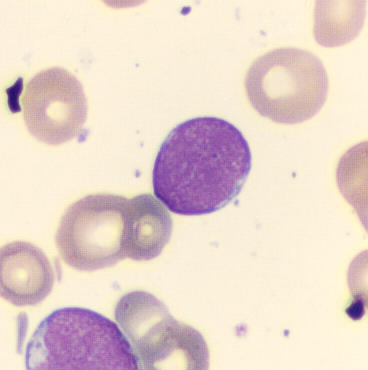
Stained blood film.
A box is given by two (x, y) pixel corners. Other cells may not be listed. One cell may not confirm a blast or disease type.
Lymphoblast: (2, 301)-(113, 370)
Lymphoblast: (151, 115)-(253, 216)